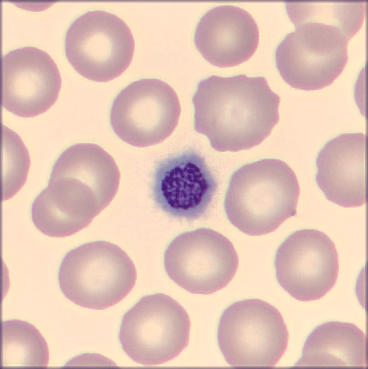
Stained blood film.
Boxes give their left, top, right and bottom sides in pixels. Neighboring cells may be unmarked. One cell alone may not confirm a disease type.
left=149, top=151, right=216, bottom=221: giant platelet